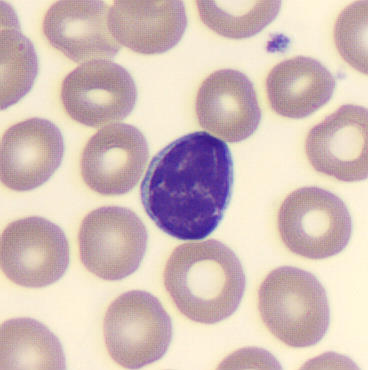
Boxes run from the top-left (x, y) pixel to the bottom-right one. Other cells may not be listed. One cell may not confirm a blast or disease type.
Blood smear, cell morphology.
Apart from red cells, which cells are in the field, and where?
Chronic lymphocytic leukemia cell: (140, 127) to (239, 241)